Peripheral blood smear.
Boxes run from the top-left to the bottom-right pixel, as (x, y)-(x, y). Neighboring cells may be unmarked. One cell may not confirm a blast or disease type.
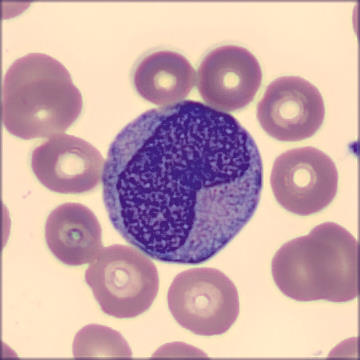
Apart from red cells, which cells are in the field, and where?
Acute promyelocytic leukemia (AML-M3) cell: (100, 98)-(265, 267)